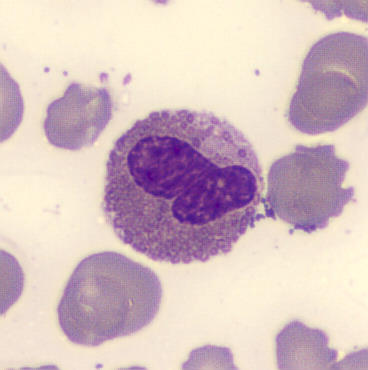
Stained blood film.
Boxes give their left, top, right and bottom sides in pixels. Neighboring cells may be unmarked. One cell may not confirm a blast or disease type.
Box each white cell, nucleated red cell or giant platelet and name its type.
Eosinophil: left=98, top=105, right=263, bottom=269